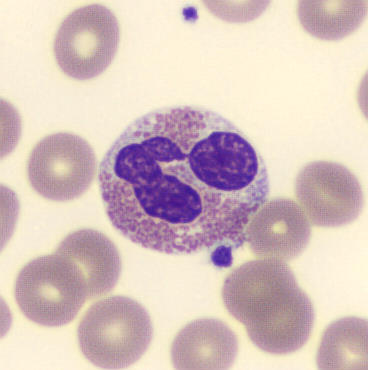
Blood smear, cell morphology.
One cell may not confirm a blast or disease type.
Classified as an eosinophil.